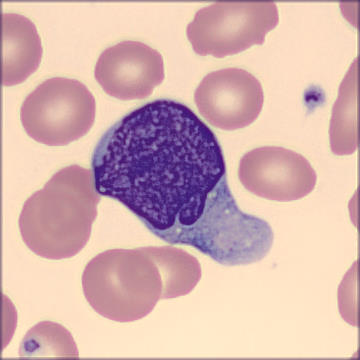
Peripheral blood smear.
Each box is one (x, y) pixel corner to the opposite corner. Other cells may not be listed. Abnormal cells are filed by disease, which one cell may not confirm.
(90, 99) to (255, 263): undifferentiated blast